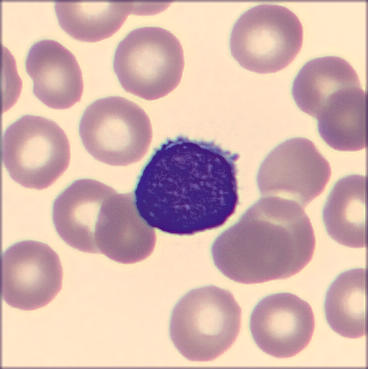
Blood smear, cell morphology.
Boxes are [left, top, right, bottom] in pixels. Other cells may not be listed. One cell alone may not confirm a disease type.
[132, 133, 240, 236]: lymphoblast